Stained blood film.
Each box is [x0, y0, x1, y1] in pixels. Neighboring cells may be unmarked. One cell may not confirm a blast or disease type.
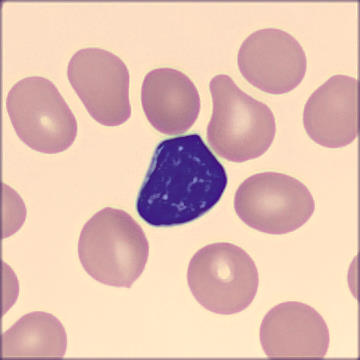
Chronic lymphocytic leukemia cell: [135, 131, 228, 226]